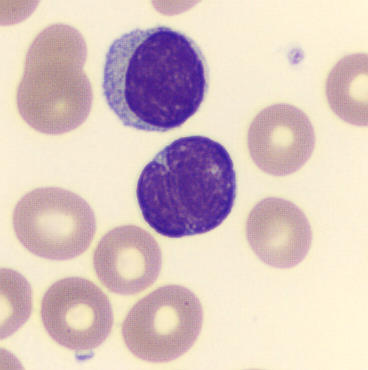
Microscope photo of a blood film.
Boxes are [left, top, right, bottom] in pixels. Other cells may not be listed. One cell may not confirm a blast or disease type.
Lymphocyte: [99, 24, 209, 133]
Follicular lymphoma cell: [134, 134, 239, 240]